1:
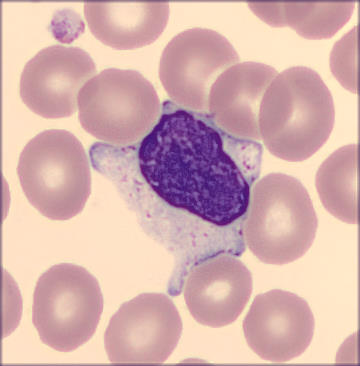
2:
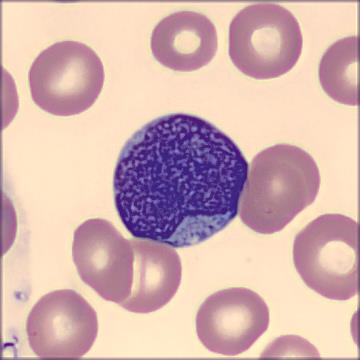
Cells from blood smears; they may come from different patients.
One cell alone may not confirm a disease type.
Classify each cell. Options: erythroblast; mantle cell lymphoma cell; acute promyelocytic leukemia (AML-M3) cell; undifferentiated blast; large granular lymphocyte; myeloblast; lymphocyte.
1: large granular lymphocyte
2: myeloblast